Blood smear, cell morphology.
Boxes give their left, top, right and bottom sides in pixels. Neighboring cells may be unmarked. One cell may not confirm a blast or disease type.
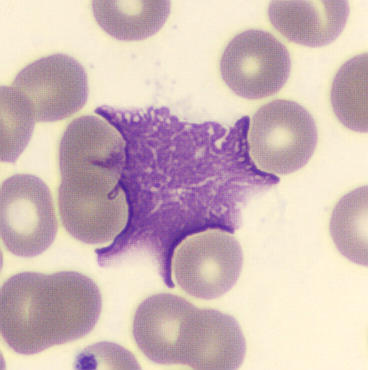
Lysed cell: left=83, top=102, right=273, bottom=285